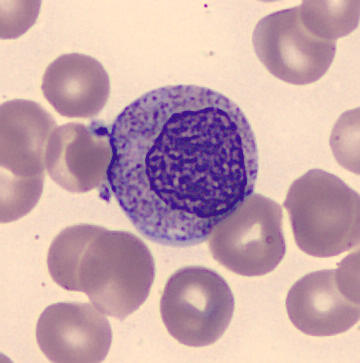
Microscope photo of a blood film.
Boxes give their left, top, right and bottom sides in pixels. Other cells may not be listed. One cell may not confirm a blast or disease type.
left=103, top=83, right=260, bottom=247: myelocyte